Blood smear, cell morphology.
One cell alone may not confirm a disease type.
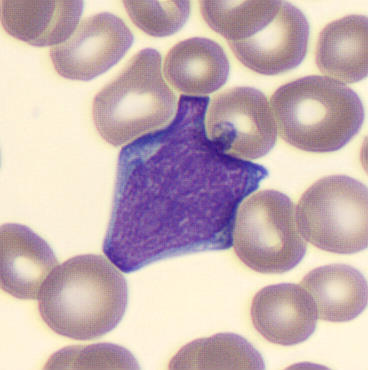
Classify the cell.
The cell is a myeloblast.